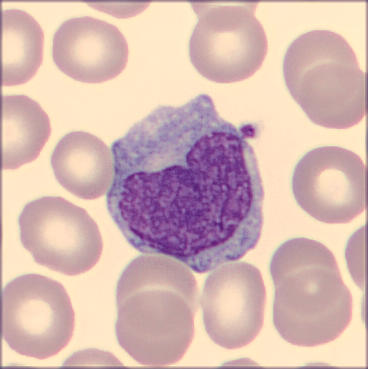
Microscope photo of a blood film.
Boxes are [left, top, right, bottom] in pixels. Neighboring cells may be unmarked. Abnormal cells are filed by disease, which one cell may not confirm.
[102, 96, 265, 276]: monocyte